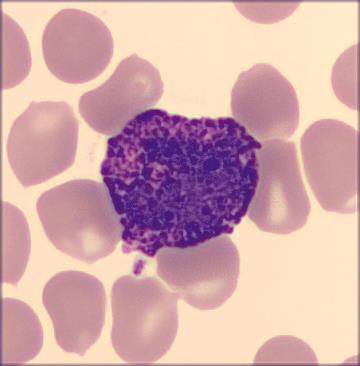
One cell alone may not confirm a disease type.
Stained blood film.
Basophil.